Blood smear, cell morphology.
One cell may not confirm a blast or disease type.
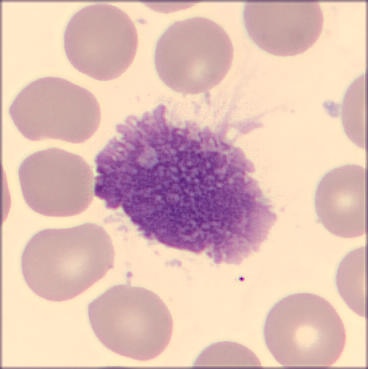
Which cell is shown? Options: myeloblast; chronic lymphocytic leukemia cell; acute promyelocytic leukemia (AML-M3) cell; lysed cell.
Lysed cell.